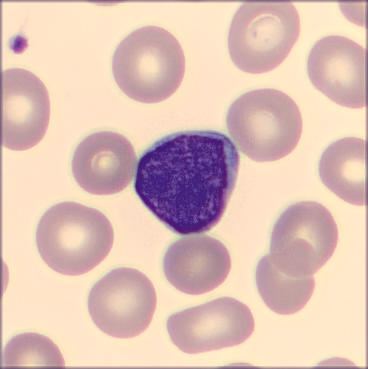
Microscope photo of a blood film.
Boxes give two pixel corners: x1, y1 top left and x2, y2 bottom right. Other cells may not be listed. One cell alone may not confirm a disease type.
Chronic lymphocytic leukemia cell: x1=132 y1=124 x2=241 y2=234